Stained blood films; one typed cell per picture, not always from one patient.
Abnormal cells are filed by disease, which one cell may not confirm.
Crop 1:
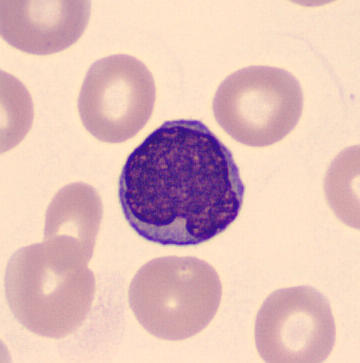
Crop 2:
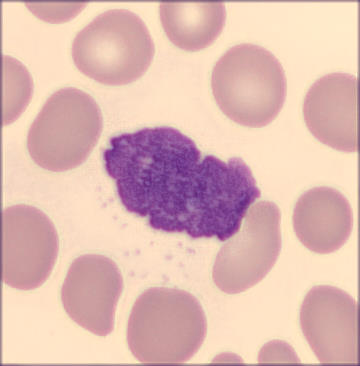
Crop 1: marginal zone lymphoma cell
Crop 2: lysed cell